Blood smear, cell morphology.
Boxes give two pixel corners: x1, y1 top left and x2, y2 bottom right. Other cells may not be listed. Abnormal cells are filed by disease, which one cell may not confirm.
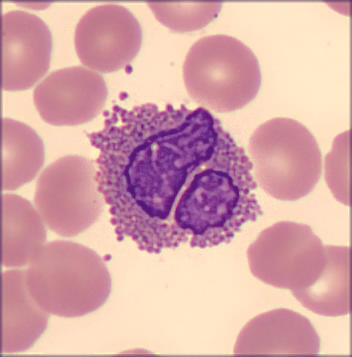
x1=87 y1=98 x2=259 y2=255: eosinophil